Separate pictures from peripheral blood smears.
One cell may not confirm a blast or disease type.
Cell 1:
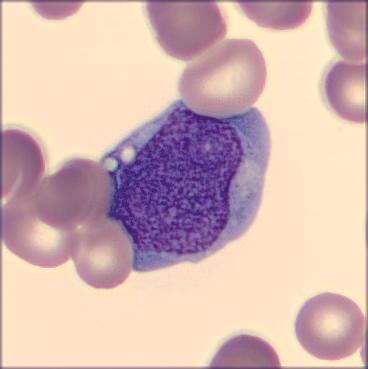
Lymphoblast.
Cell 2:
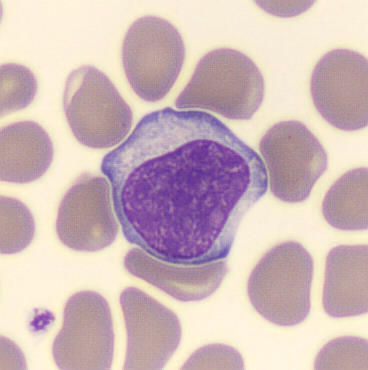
Hyperbasophilic/activated lymphocyte.
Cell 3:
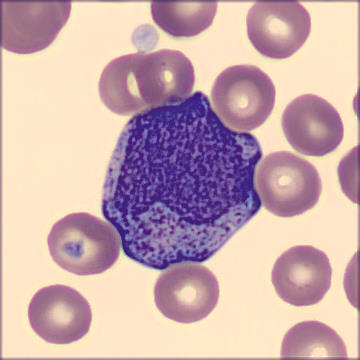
Acute promyelocytic leukemia (AML-M3) cell.
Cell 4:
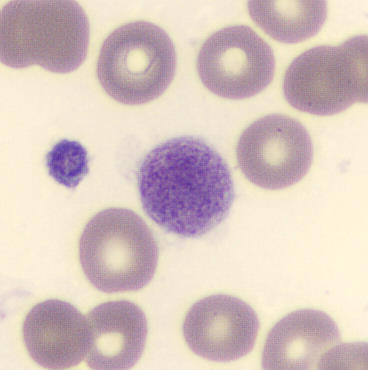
Giant platelet.
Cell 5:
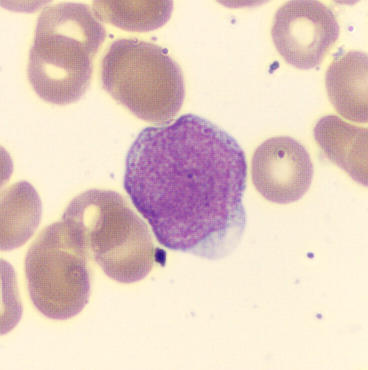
Acute promyelocytic leukemia (AML-M3) cell.
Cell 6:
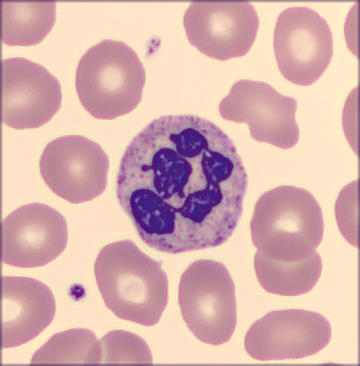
Neutrophil.